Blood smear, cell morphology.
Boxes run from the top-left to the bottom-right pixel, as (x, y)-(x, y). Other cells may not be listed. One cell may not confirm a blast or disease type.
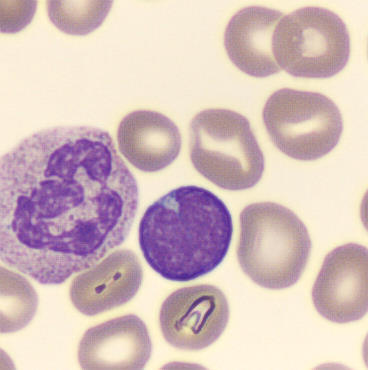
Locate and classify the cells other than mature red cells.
Neutrophil: (4, 117)-(120, 243)
Follicular lymphoma cell: (137, 182)-(237, 282)